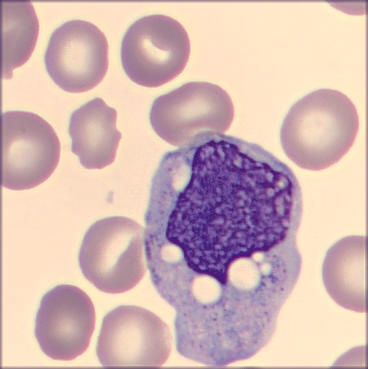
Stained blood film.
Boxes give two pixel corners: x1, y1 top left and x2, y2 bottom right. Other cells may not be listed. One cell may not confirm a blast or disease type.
Monocyte: x1=139 y1=126 x2=305 y2=365